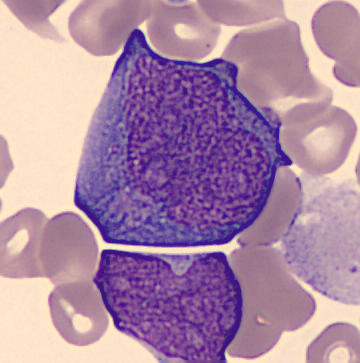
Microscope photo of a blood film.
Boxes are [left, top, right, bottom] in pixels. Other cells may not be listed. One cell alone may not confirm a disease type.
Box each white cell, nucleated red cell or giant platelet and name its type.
Myeloblast: [77, 34, 290, 246]
Undifferentiated blast: [92, 245, 246, 362]